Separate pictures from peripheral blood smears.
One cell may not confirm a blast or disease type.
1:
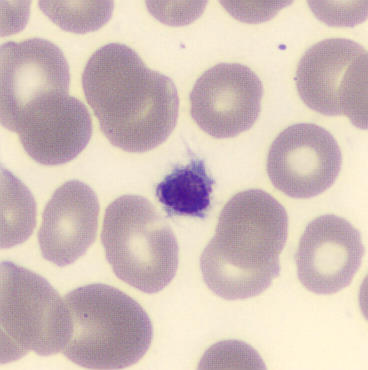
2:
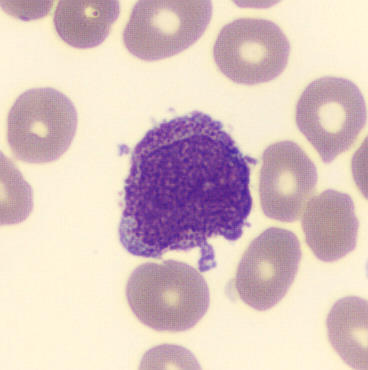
1: giant platelet
2: acute promyelocytic leukemia (AML-M3) cell